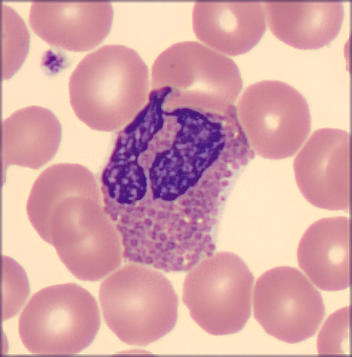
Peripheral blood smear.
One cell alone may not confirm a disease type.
Eosinophil.